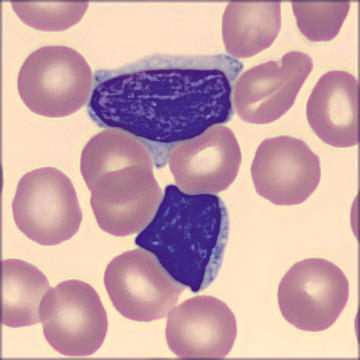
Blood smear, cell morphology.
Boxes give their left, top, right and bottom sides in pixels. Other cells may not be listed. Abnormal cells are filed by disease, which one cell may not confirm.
left=87, top=50, right=240, bottom=167: chronic lymphocytic leukemia cell
left=136, top=183, right=232, bottom=291: chronic lymphocytic leukemia cell